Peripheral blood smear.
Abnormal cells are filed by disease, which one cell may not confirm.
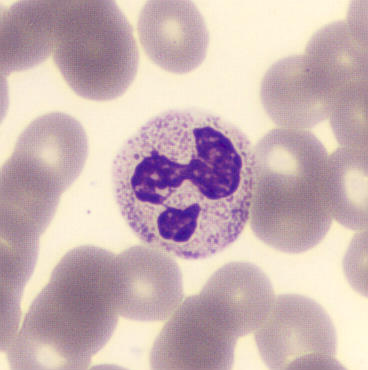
Classified as a neutrophil.